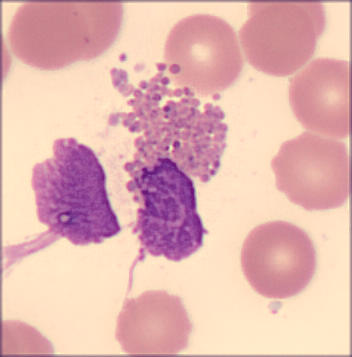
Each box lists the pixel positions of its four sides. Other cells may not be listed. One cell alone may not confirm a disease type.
Stained blood film.
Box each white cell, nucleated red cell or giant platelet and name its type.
Lysed cell: left=30, top=134, right=119, bottom=247
Eosinophil: left=90, top=69, right=227, bottom=256